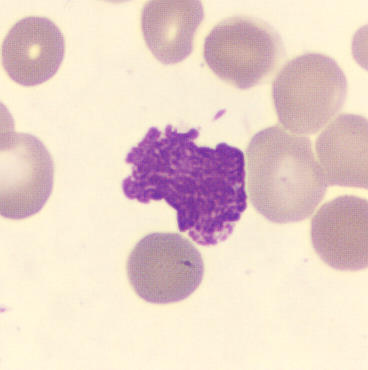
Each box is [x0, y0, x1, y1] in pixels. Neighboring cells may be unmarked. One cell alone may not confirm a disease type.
Peripheral blood smear.
[121, 122, 248, 249]: lysed cell